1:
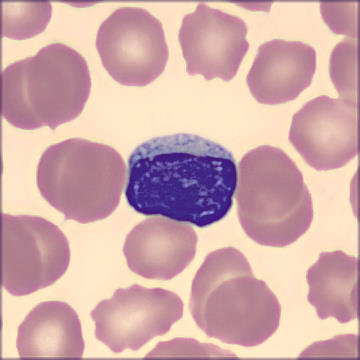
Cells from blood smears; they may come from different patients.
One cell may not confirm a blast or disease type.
Chronic lymphocytic leukemia cell.
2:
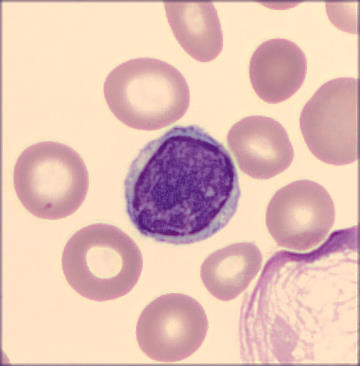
Chronic lymphocytic leukemia cell.
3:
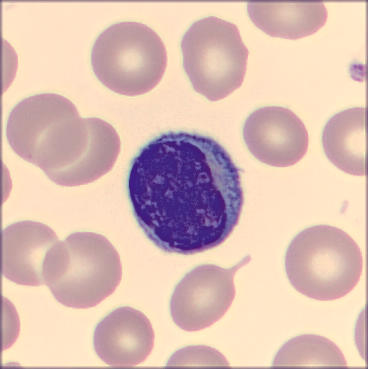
Chronic lymphocytic leukemia cell.
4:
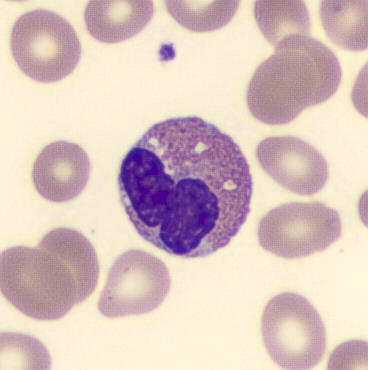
Eosinophil.
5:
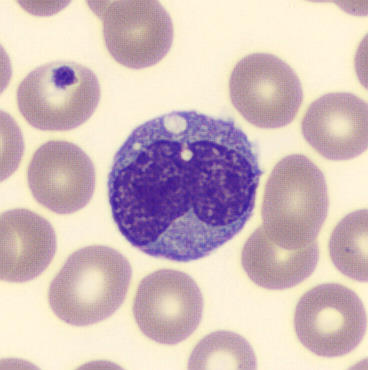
Monocyte.
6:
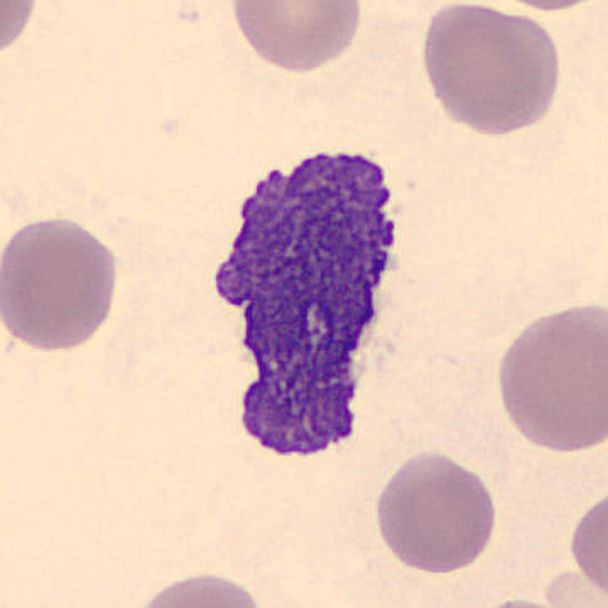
Lysed cell.